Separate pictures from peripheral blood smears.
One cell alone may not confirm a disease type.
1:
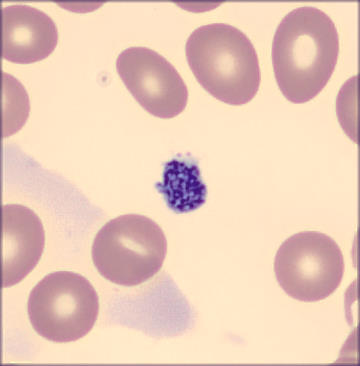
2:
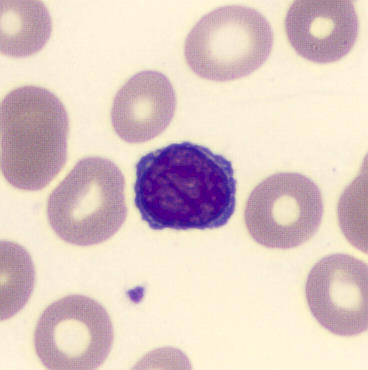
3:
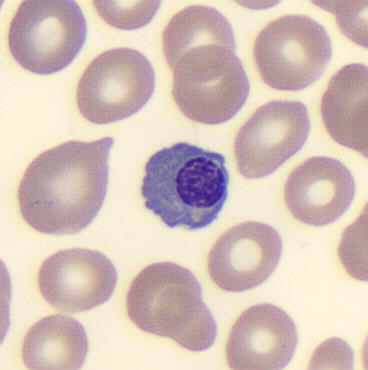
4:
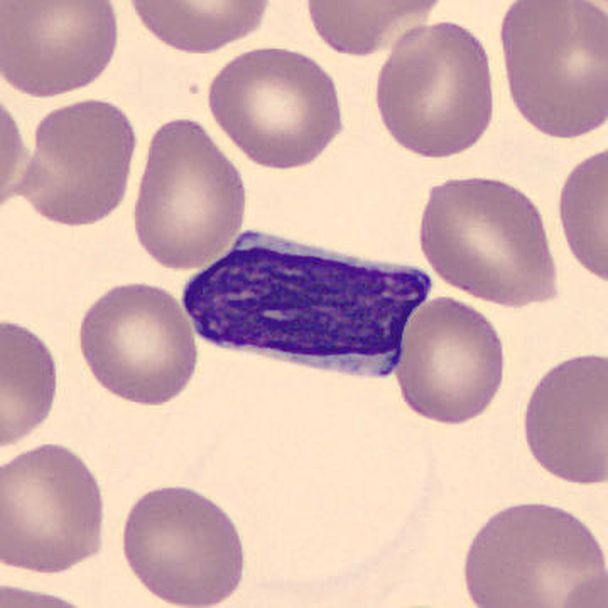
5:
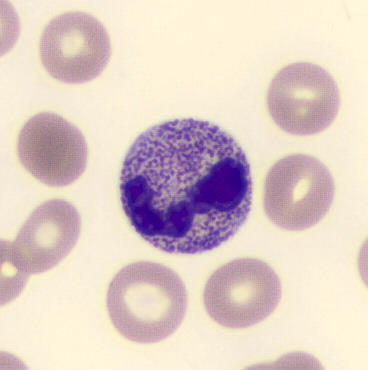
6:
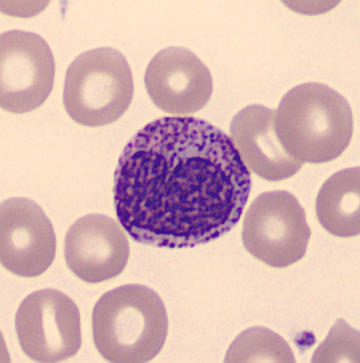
1: giant platelet
2: lymphocyte
3: erythroblast
4: chronic lymphocytic leukemia cell
5: neutrophil
6: metamyelocyte